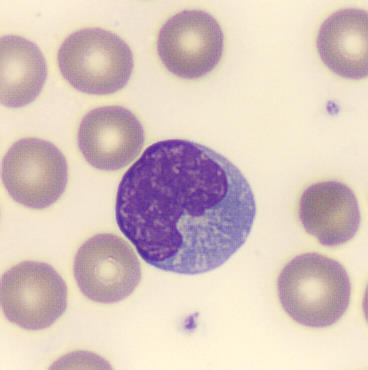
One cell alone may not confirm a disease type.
Peripheral blood smear.
This is a hyperbasophilic/activated lymphocyte.